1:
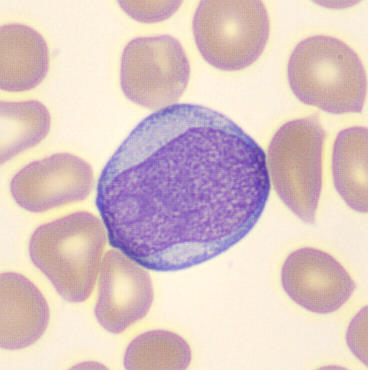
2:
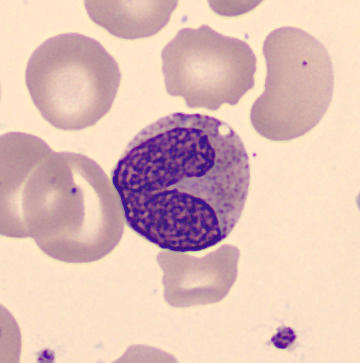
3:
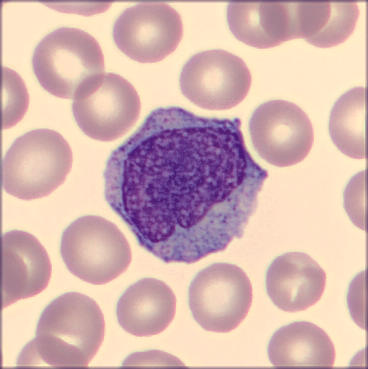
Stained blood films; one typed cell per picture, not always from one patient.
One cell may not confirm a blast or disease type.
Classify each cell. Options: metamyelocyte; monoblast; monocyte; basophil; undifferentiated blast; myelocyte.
1: undifferentiated blast
2: metamyelocyte
3: monocyte